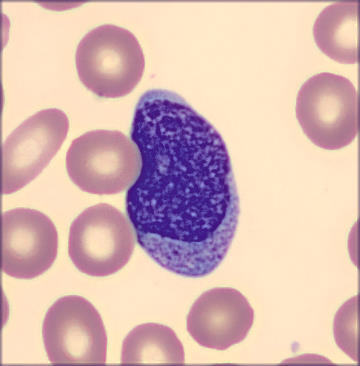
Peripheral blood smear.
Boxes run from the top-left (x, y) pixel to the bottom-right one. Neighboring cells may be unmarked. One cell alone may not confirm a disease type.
Myeloblast: (122, 87) to (241, 277)